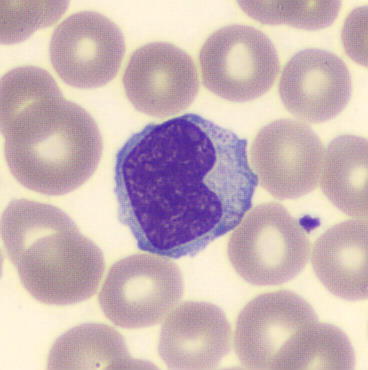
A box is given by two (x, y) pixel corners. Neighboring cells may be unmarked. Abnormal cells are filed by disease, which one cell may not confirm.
Peripheral blood smear.
Hyperbasophilic/activated lymphocyte: (111, 112)-(258, 261)